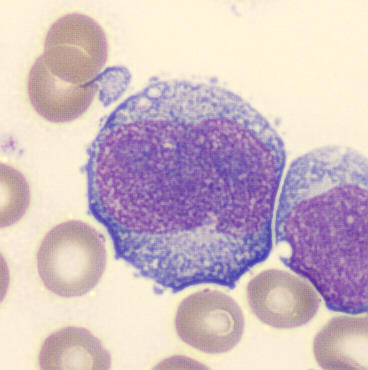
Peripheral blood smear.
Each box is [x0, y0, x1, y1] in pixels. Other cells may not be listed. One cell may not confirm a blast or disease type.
Monoblast: [82, 67, 290, 296]
Monoblast: [284, 116, 364, 312]